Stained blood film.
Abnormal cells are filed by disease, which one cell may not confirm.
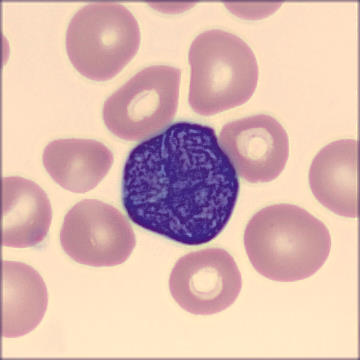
Classified as an undifferentiated blast.